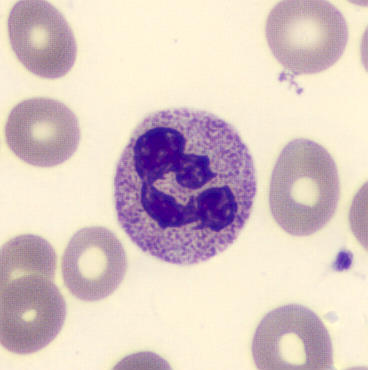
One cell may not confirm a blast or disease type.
Microscope photo of a blood film.
Cell type: neutrophil.